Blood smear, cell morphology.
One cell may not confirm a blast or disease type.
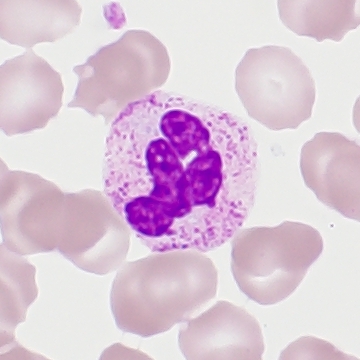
Neutrophil.